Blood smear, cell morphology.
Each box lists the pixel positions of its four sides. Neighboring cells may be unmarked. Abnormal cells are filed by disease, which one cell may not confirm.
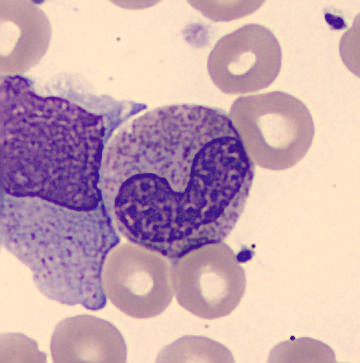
Monocyte: left=0, top=77, right=122, bottom=323
Metamyelocyte: left=101, top=101, right=254, bottom=260